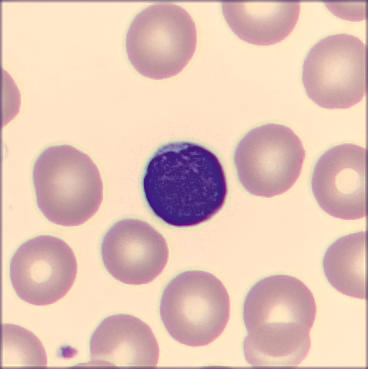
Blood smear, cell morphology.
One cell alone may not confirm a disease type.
Classified as a follicular lymphoma cell.